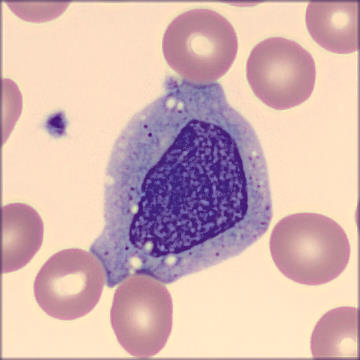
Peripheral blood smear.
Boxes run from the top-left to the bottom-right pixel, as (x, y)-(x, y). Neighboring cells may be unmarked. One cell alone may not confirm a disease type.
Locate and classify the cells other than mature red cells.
Monocyte: (98, 75)-(274, 286)